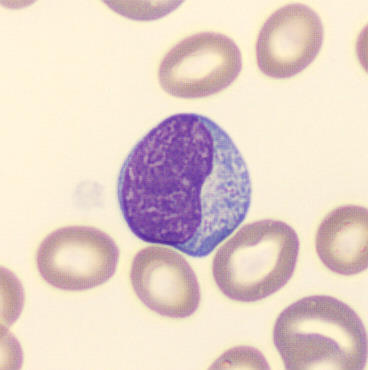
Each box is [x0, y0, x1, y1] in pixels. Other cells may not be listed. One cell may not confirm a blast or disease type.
Peripheral blood smear.
[114, 105, 255, 259]: hyperbasophilic/activated lymphocyte